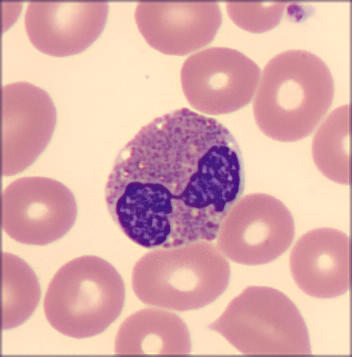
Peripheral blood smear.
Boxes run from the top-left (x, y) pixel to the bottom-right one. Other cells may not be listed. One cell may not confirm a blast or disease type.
(103, 105) to (246, 249): eosinophil